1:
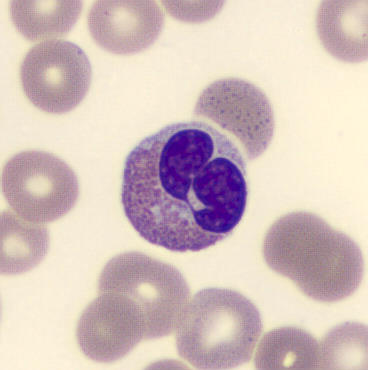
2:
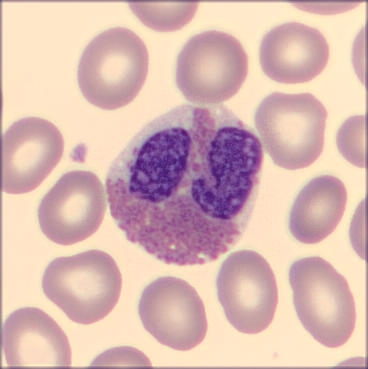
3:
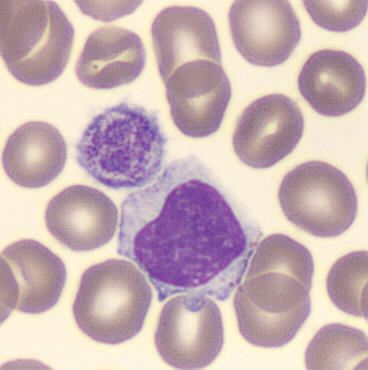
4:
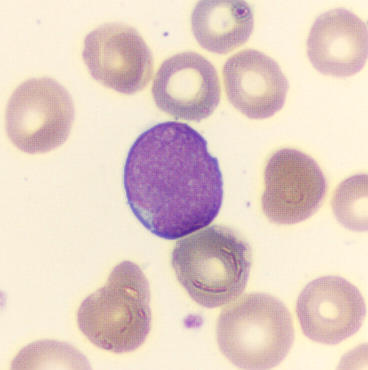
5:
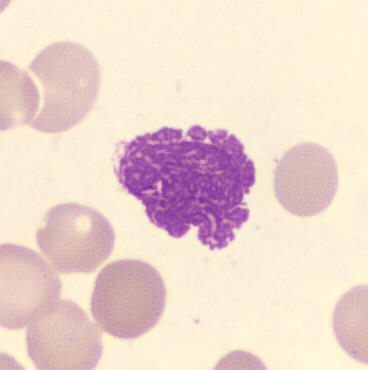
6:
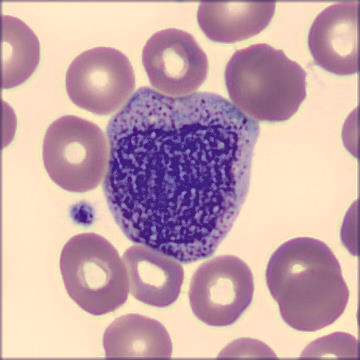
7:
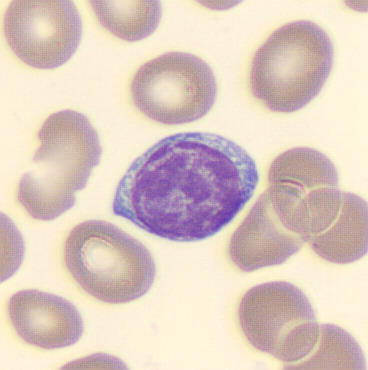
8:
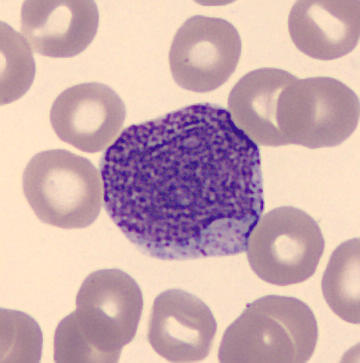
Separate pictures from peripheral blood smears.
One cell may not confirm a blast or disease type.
1: eosinophil
2: eosinophil
3: large granular lymphocyte
4: lymphoblast
5: lysed cell
6: acute promyelocytic leukemia (AML-M3) cell
7: chronic lymphocytic leukemia cell
8: promyelocyte